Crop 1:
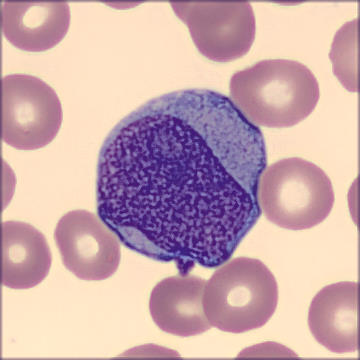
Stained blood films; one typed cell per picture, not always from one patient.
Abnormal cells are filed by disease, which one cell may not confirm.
Myeloblast.
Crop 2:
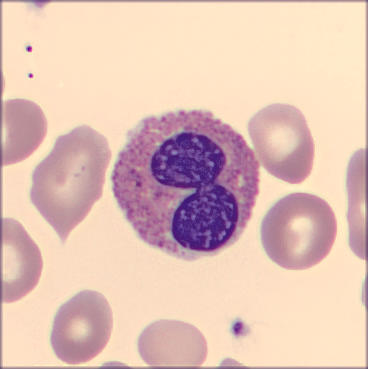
Eosinophil.